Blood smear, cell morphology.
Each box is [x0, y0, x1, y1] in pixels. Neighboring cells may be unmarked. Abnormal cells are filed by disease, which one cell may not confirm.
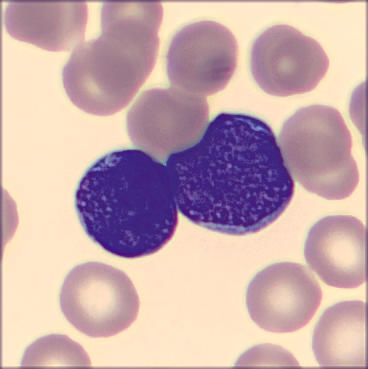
[73, 145, 178, 258]: lymphoblast
[166, 110, 293, 237]: lymphoblast